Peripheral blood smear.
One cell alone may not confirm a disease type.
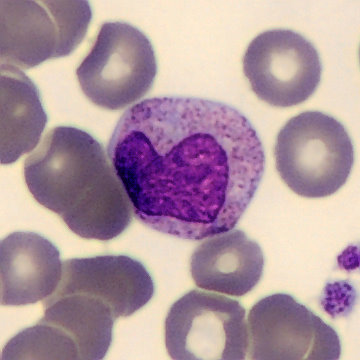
The cell is a metamyelocyte.